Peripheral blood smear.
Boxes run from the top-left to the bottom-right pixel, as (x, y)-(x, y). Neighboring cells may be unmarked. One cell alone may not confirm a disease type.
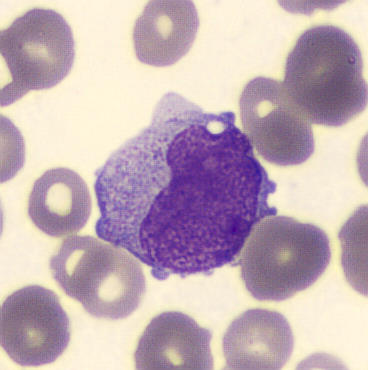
Monoblast: (90, 101)-(277, 279)